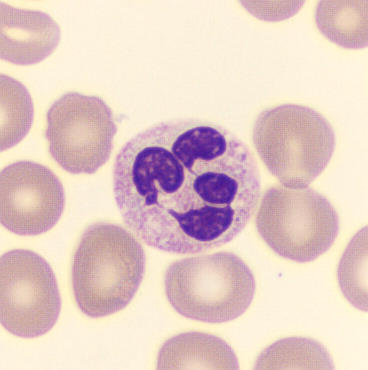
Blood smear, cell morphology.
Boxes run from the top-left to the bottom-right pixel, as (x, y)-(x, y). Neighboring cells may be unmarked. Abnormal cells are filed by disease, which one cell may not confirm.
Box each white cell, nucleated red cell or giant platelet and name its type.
Neutrophil: (111, 116)-(261, 257)